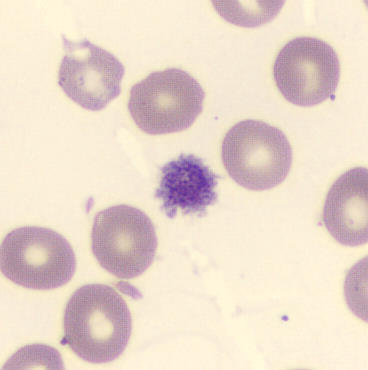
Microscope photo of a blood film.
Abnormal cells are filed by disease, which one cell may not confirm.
The cell is a giant platelet.